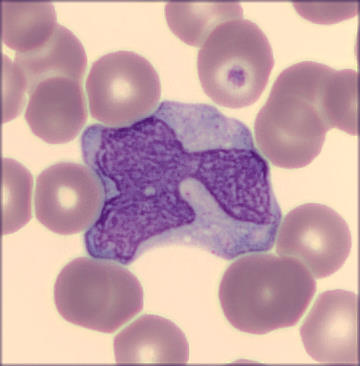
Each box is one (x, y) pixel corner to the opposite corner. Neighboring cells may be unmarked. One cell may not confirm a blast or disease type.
Blood smear, cell morphology.
Monocyte: (79, 97) to (277, 266)